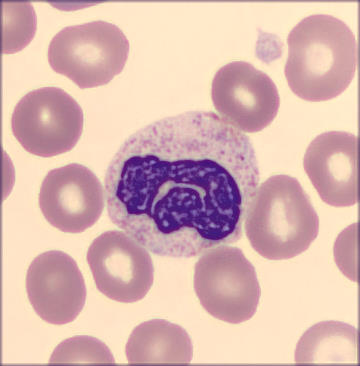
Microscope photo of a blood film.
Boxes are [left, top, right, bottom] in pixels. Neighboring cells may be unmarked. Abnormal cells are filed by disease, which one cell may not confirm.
Neutrophil: [103, 109, 259, 260]